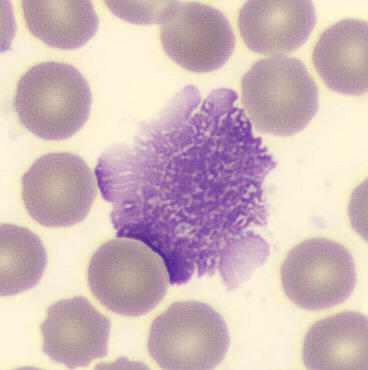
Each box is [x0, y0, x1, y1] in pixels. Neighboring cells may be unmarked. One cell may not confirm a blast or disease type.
Stained blood film.
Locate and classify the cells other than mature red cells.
Lysed cell: [102, 84, 278, 289]